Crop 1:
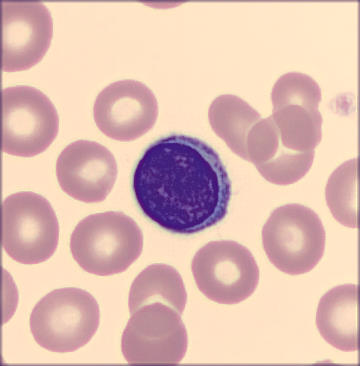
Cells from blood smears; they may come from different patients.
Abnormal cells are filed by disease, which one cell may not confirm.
Lymphocyte.
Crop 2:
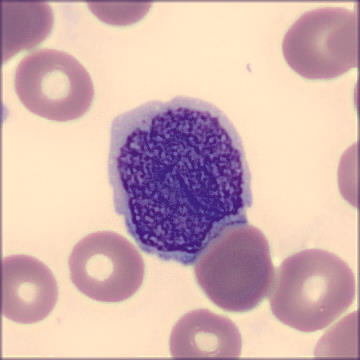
Acute promyelocytic leukemia (AML-M3) cell.
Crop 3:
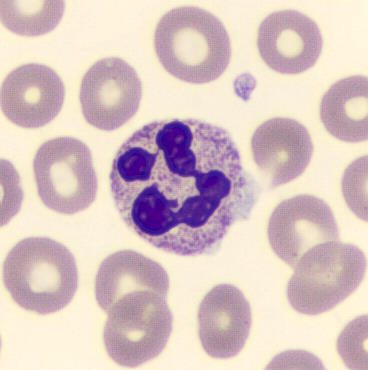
Neutrophil.
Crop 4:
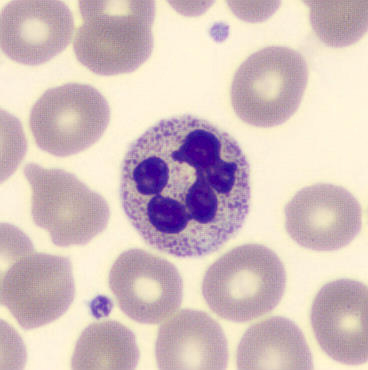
Neutrophil.